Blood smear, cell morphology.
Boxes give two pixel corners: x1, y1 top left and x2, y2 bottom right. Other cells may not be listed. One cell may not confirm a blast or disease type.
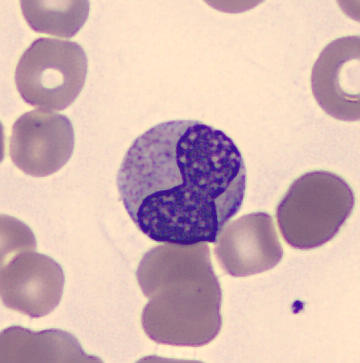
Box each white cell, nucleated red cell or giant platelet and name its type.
Metamyelocyte: x1=115 y1=106 x2=249 y2=238